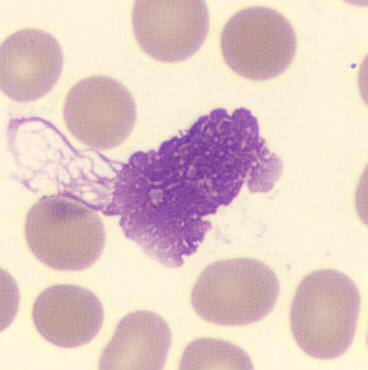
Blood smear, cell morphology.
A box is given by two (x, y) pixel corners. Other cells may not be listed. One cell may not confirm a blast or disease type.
Lysed cell: (111, 105)-(281, 270)